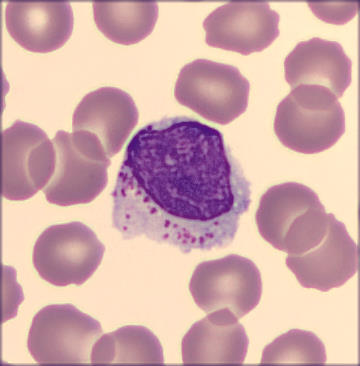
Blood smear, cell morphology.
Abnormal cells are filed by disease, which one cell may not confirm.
Large granular lymphocyte.